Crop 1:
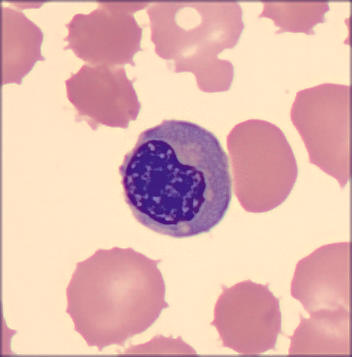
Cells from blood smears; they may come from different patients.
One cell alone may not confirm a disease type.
Erythroblast.
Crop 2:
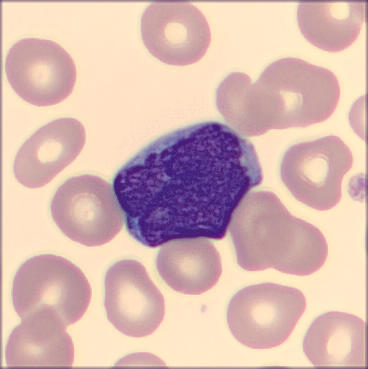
Lymphoblast.
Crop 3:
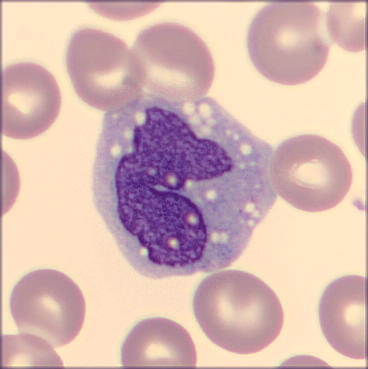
Monocyte.
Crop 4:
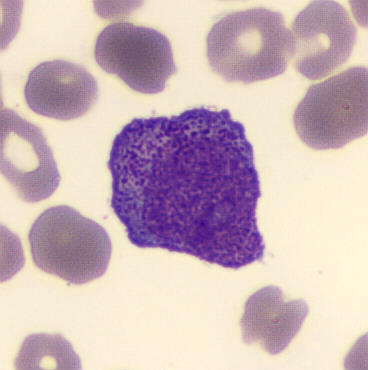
Acute promyelocytic leukemia (AML-M3) cell.